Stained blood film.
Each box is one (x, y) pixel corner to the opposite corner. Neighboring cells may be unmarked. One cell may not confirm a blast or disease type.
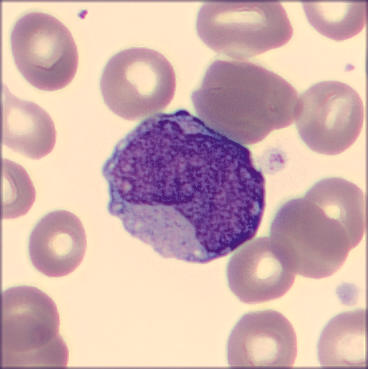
(100, 107) to (264, 266): acute promyelocytic leukemia (AML-M3) cell